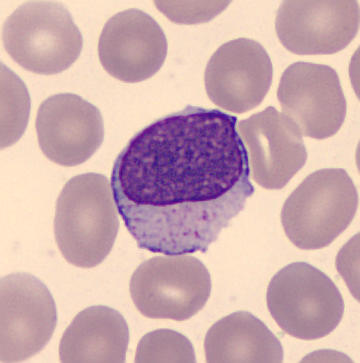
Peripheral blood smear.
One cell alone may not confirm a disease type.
Cell type: large granular lymphocyte.